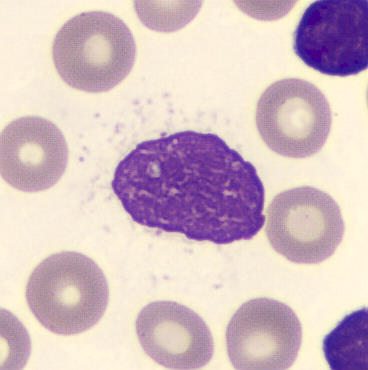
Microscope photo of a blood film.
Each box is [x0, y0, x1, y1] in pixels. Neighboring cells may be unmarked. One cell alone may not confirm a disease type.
Lysed cell: [110, 127, 267, 246]